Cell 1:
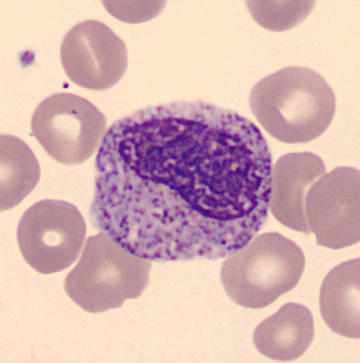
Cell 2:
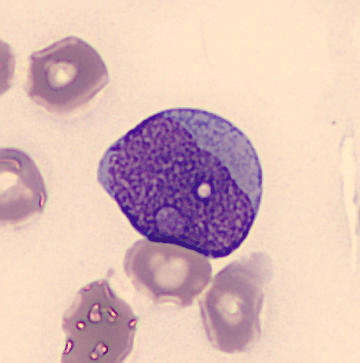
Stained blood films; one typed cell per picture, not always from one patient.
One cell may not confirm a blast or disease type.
Cell 1: metamyelocyte
Cell 2: myeloblast